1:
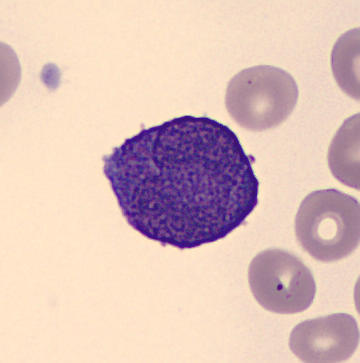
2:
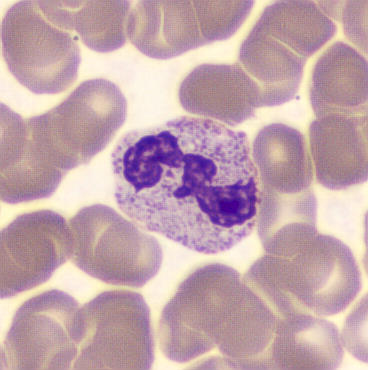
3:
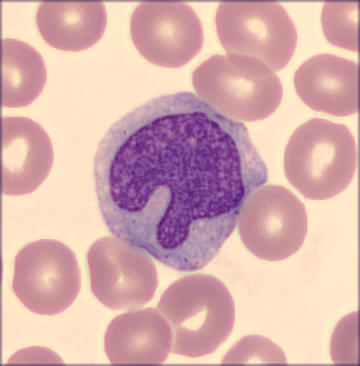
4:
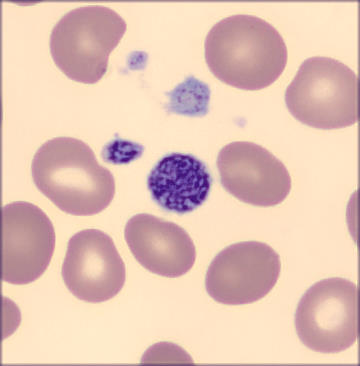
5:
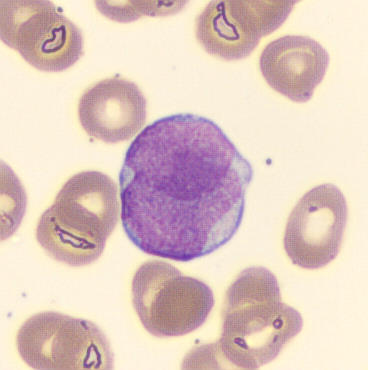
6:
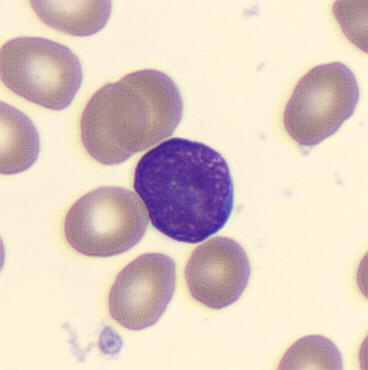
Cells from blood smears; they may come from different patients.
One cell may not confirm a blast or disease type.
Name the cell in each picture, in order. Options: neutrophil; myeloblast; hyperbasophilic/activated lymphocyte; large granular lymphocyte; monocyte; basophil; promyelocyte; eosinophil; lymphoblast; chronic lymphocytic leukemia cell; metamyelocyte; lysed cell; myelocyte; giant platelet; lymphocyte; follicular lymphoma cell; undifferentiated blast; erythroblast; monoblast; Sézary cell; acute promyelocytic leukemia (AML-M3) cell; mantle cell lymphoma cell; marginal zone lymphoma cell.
1: acute promyelocytic leukemia (AML-M3) cell
2: neutrophil
3: monocyte
4: giant platelet
5: acute promyelocytic leukemia (AML-M3) cell
6: lymphoblast